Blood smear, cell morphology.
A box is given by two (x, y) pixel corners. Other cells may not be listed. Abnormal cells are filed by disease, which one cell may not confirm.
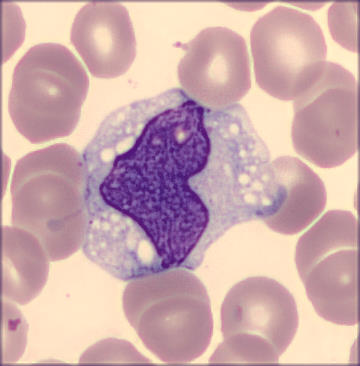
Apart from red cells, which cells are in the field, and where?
Monocyte: (79, 85)-(268, 282)